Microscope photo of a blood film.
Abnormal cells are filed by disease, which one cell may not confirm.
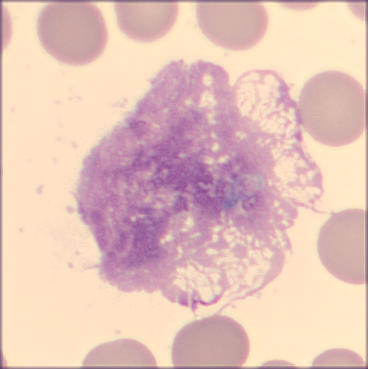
Classified as a lysed cell.